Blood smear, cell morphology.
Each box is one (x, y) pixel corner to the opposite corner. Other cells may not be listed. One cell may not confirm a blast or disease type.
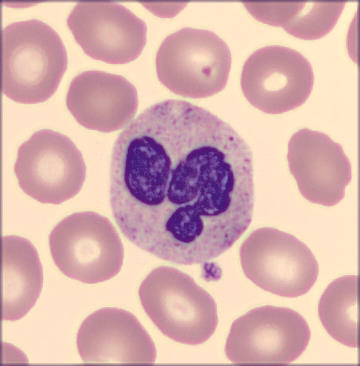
Neutrophil: (108, 99) to (255, 267)